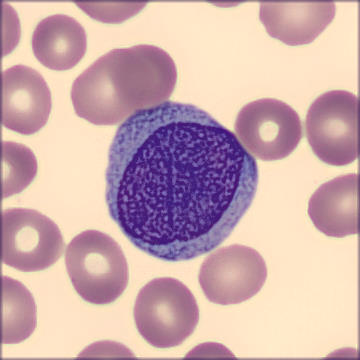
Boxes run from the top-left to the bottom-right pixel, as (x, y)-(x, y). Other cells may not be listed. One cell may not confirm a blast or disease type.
Peripheral blood smear.
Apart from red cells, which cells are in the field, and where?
Acute promyelocytic leukemia (AML-M3) cell: (102, 100)-(259, 262)